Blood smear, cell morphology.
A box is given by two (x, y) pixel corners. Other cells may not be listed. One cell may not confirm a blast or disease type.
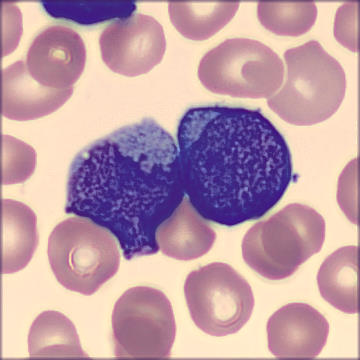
(66, 118)-(184, 258): lymphoblast
(175, 101)-(295, 226): lymphoblast